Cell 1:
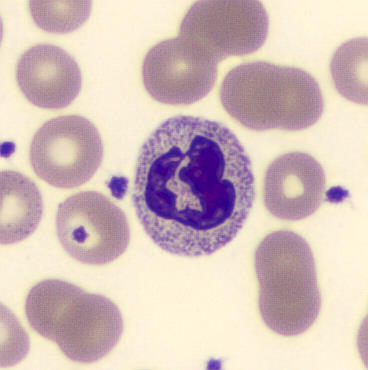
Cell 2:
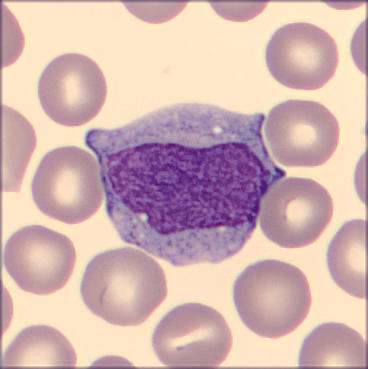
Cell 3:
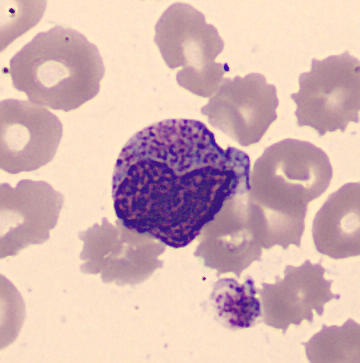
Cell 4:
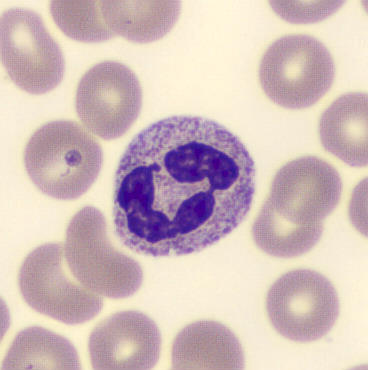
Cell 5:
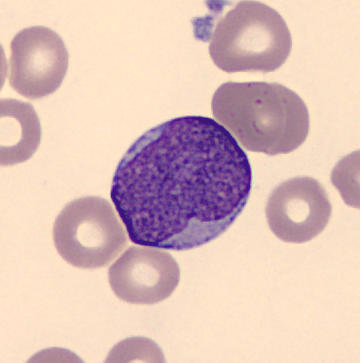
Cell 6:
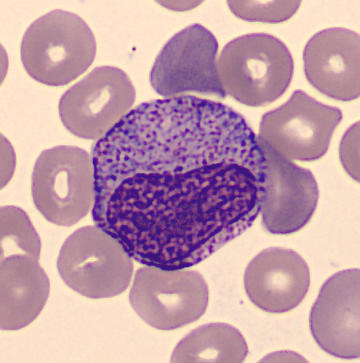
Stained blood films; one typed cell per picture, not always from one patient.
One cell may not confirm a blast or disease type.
Cell 1: neutrophil
Cell 2: monocyte
Cell 3: metamyelocyte
Cell 4: neutrophil
Cell 5: myeloblast
Cell 6: promyelocyte